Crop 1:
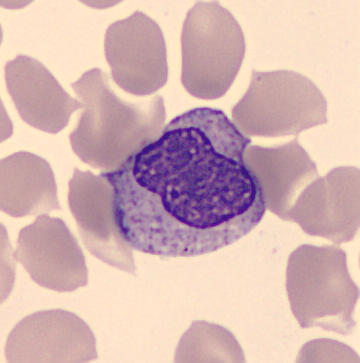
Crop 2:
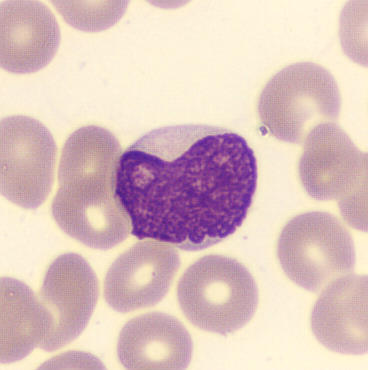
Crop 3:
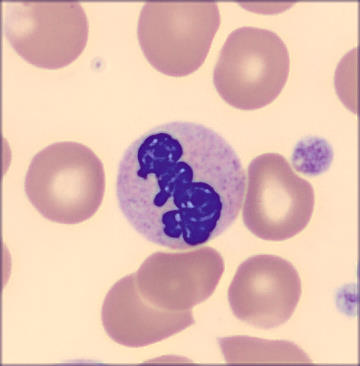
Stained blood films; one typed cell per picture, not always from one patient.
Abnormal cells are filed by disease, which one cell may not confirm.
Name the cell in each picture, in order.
Crop 1: myelocyte
Crop 2: myeloblast
Crop 3: neutrophil